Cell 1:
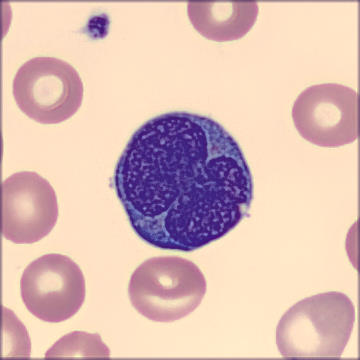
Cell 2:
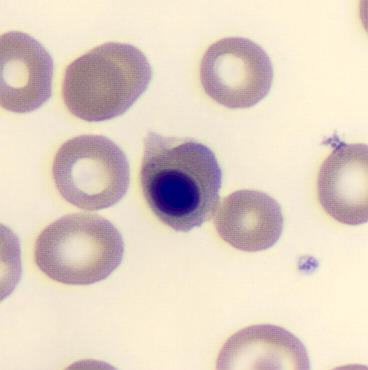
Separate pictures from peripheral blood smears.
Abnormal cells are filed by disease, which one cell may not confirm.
Cell 1: acute promyelocytic leukemia (AML-M3) cell
Cell 2: erythroblast